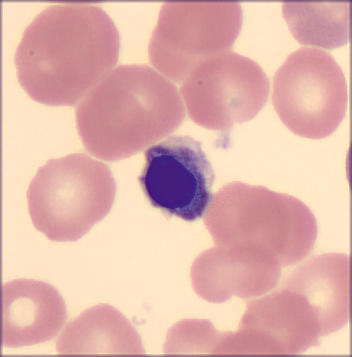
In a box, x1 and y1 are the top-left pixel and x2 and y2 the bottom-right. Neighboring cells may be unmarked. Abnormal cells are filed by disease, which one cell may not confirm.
Peripheral blood smear.
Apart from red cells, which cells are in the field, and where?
Erythroblast: x1=139 y1=136 x2=216 y2=221